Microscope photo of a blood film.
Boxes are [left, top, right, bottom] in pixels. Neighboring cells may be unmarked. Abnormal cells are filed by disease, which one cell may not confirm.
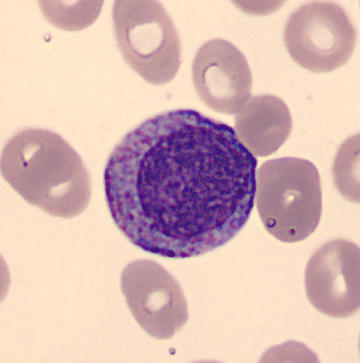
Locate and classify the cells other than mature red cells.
Promyelocyte: [100, 107, 256, 261]